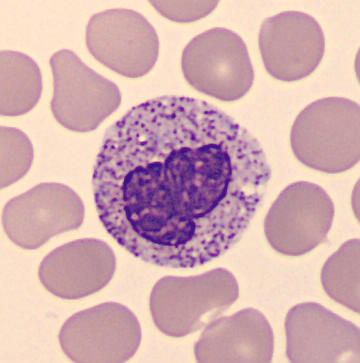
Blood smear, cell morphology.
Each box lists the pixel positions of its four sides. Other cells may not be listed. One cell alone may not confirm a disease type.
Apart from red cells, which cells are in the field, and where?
Metamyelocyte: left=90, top=92, right=267, bottom=273